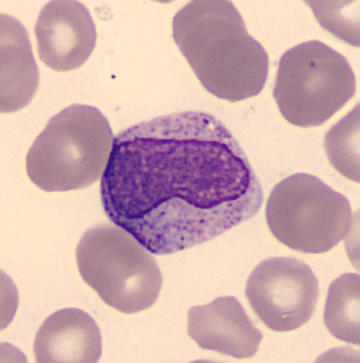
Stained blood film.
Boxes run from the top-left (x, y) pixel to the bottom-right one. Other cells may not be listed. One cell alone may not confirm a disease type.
(97, 105) to (260, 256): myelocyte